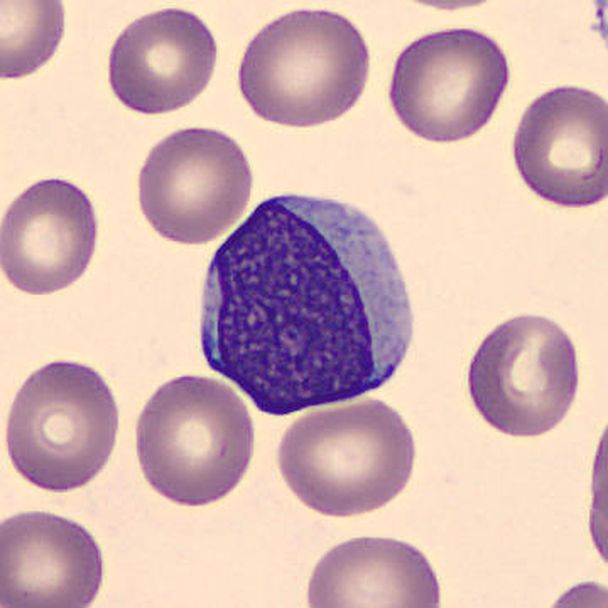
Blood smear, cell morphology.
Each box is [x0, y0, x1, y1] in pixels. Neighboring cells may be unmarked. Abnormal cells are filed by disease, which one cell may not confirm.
[199, 192, 417, 417]: myeloblast